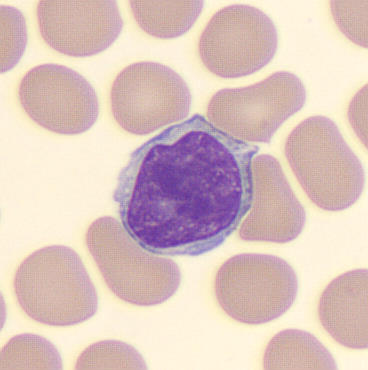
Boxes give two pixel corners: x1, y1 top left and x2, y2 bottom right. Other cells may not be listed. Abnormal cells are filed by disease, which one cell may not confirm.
Peripheral blood smear.
Mantle cell lymphoma cell: x1=113 y1=109 x2=254 y2=260